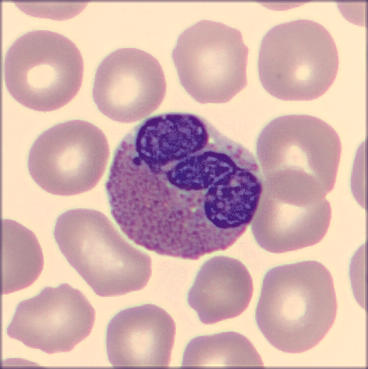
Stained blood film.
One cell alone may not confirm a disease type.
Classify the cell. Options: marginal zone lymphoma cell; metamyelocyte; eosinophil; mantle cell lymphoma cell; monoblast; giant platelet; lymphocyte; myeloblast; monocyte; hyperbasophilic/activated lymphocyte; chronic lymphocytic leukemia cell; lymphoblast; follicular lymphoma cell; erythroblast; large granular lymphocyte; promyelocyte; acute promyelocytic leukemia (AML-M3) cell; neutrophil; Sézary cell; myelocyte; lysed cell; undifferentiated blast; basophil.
Eosinophil.